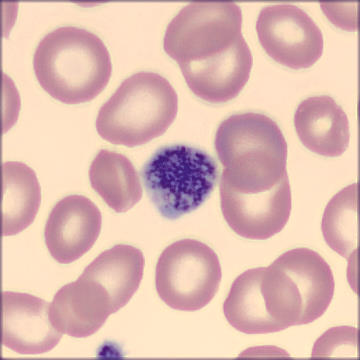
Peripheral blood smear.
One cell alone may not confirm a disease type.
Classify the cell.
This is a giant platelet.